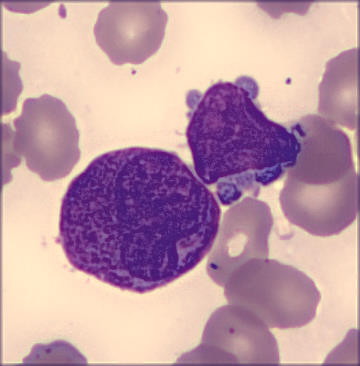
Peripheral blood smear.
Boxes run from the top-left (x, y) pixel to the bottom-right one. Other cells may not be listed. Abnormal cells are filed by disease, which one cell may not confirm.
(55, 144) to (219, 294): acute promyelocytic leukemia (AML-M3) cell
(178, 76) to (280, 203): acute promyelocytic leukemia (AML-M3) cell